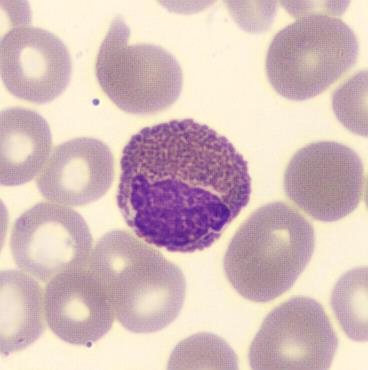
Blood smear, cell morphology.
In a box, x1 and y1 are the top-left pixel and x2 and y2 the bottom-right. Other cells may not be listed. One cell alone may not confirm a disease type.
Eosinophil: x1=114 y1=116 x2=252 y2=255